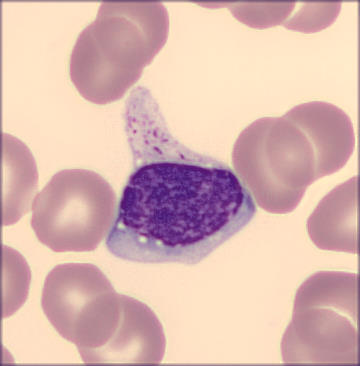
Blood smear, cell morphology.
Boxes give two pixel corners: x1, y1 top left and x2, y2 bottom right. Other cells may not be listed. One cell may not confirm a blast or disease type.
Large granular lymphocyte: x1=105 y1=150 x2=256 y2=267